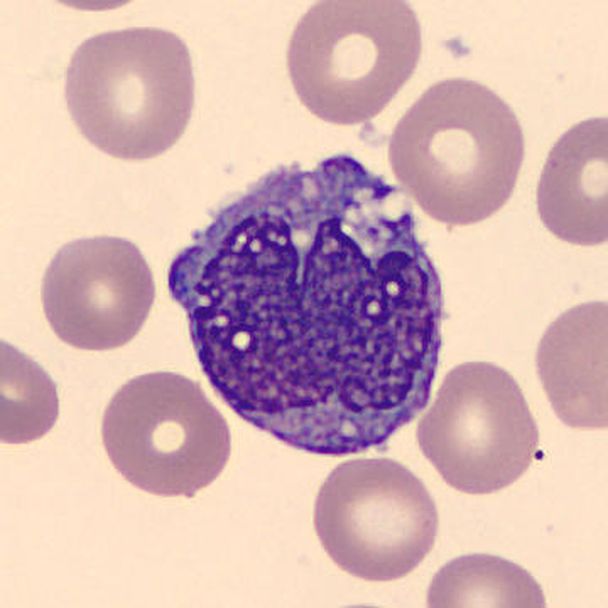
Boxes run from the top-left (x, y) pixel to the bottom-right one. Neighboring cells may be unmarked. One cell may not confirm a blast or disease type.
Microscope photo of a blood film.
(165, 153) to (453, 459): monoblast